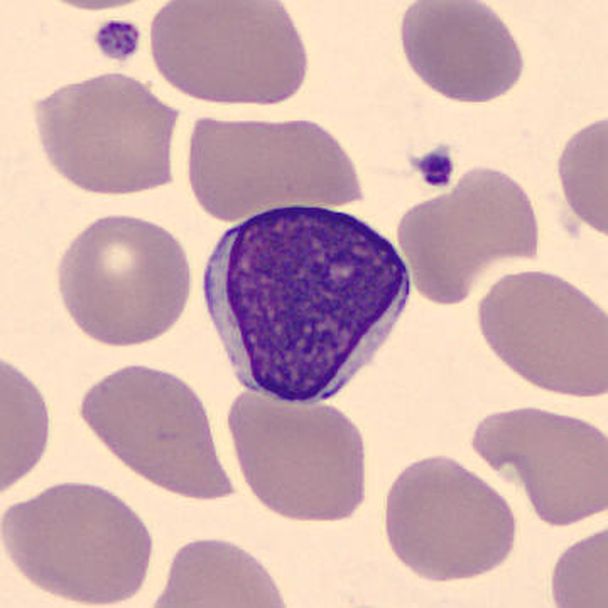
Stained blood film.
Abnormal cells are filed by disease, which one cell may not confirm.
Marginal zone lymphoma cell.